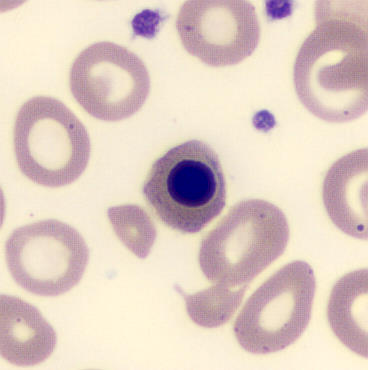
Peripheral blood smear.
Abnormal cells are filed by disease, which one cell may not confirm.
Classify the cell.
Erythroblast.